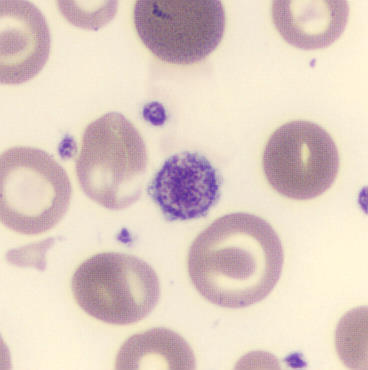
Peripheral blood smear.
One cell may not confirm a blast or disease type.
Classified as a giant platelet.